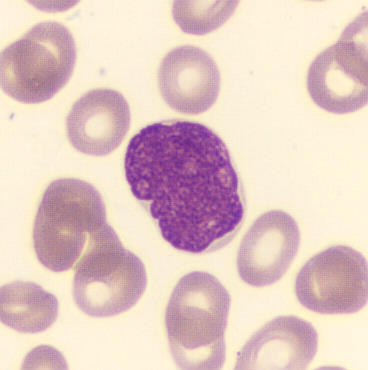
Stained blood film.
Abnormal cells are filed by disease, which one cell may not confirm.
The cell is a lymphoblast.